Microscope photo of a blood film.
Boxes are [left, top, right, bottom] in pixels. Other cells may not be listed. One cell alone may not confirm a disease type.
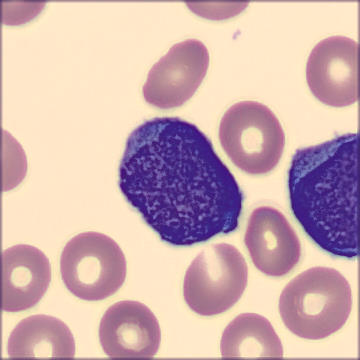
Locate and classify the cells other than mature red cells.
Acute promyelocytic leukemia (AML-M3) cell: [116, 116, 246, 249]
Acute promyelocytic leukemia (AML-M3) cell: [279, 137, 360, 244]